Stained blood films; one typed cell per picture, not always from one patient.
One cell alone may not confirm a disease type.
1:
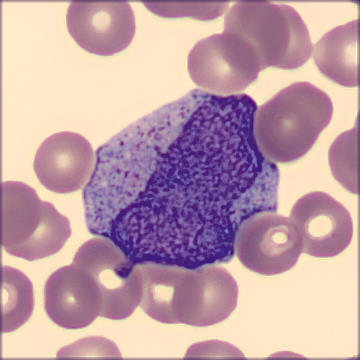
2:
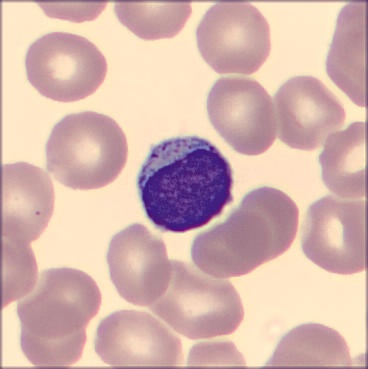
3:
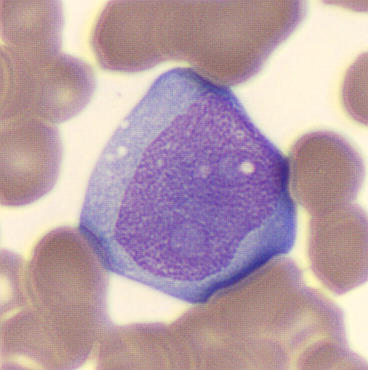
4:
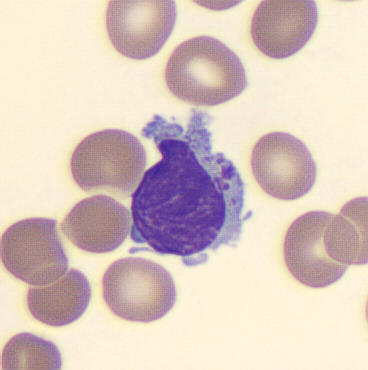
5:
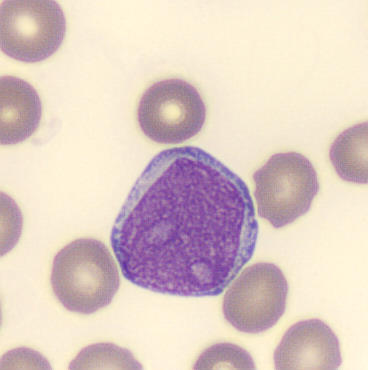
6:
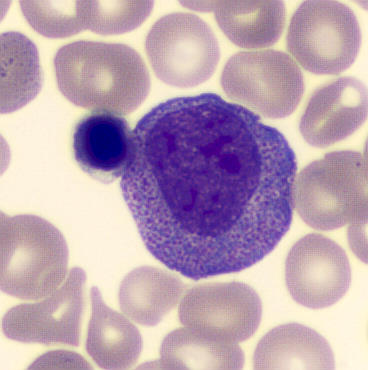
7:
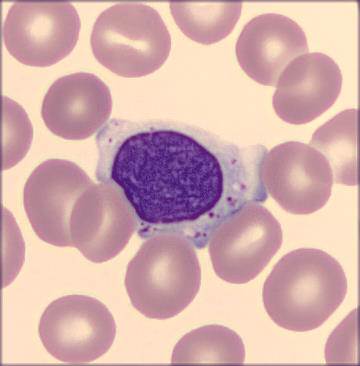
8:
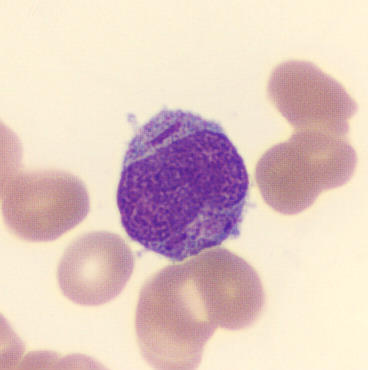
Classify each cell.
1: acute promyelocytic leukemia (AML-M3) cell
2: lymphocyte
3: monoblast
4: large granular lymphocyte
5: undifferentiated blast
6: promyelocyte
7: large granular lymphocyte
8: acute promyelocytic leukemia (AML-M3) cell